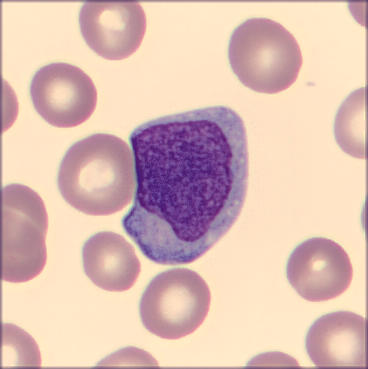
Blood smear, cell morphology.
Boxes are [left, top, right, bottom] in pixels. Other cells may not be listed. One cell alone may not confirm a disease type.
Myeloblast: [122, 105, 251, 266]